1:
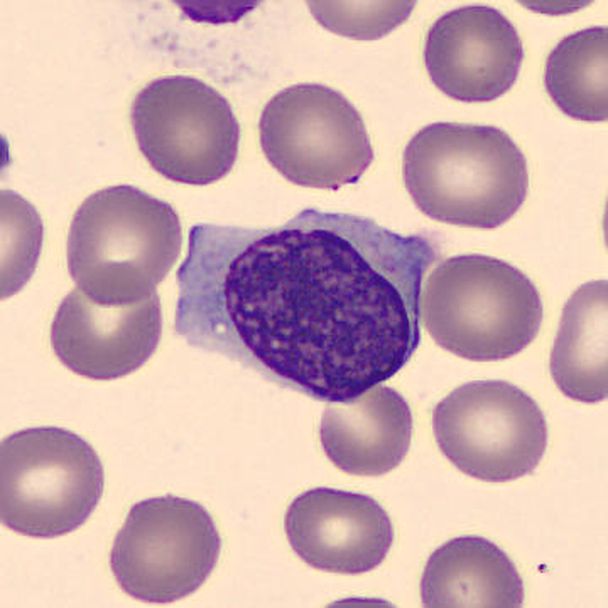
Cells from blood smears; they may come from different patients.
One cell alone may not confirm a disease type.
Marginal zone lymphoma cell.
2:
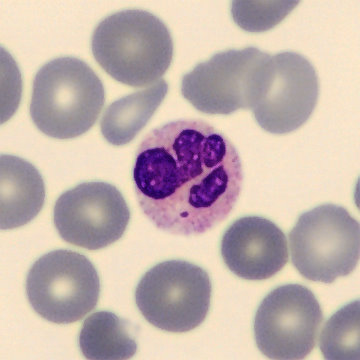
Neutrophil.
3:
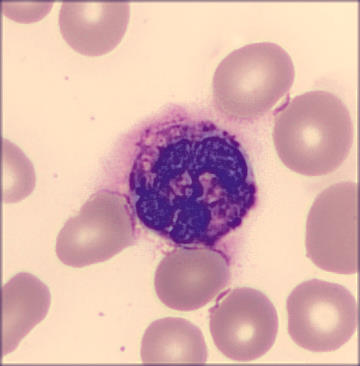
Basophil.